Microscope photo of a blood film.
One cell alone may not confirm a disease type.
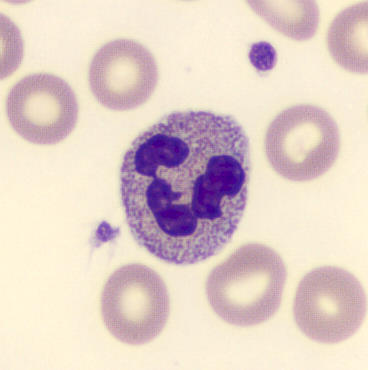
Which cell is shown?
The cell is a neutrophil.